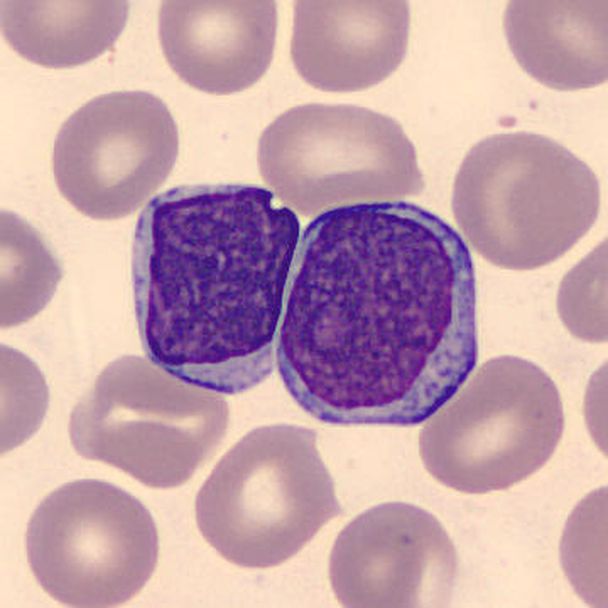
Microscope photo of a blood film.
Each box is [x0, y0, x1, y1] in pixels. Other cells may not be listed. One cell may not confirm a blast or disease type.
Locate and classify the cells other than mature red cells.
Marginal zone lymphoma cell: [130, 178, 298, 393]
Marginal zone lymphoma cell: [280, 200, 476, 427]